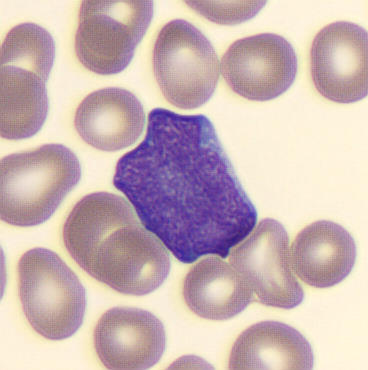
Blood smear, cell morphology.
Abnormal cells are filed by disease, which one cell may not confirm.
Classified as a myeloblast.